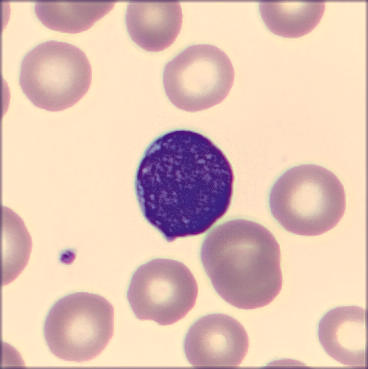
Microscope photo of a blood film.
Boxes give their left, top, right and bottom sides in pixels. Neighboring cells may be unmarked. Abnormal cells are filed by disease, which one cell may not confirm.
Lymphoblast: left=134, top=126, right=233, bottom=240